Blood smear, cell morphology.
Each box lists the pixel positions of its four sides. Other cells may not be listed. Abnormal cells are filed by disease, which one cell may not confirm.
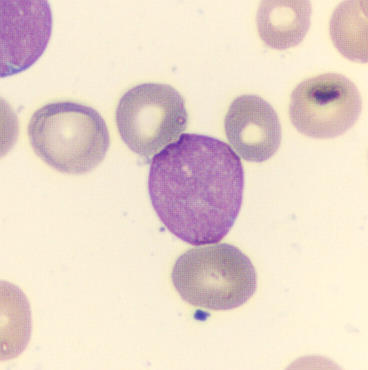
left=144, top=131, right=246, bottom=246: lymphoblast